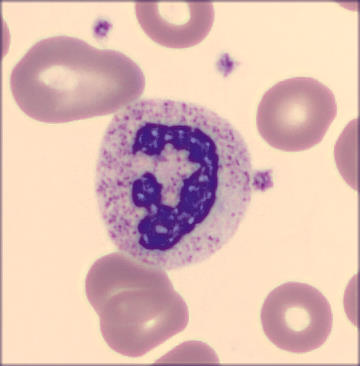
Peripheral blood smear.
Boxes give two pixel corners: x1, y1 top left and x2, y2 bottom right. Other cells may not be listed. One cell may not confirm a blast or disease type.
Neutrophil: x1=92 y1=96 x2=252 y2=272